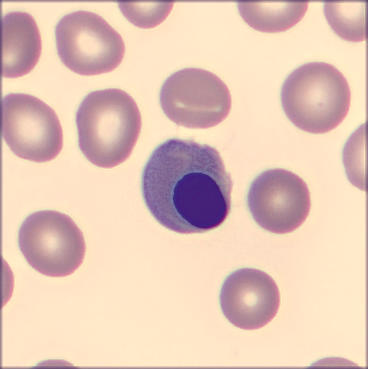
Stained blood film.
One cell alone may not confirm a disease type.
This is an erythroblast.